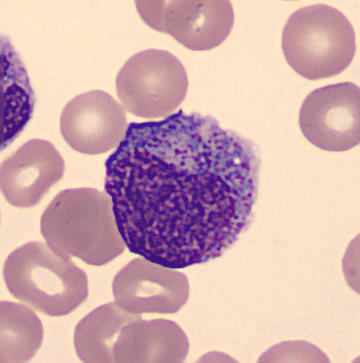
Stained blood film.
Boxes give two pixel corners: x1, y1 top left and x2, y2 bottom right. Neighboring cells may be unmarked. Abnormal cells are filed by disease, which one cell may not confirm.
Promyelocyte: x1=101 y1=106 x2=261 y2=269